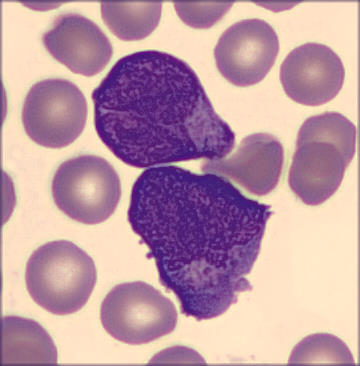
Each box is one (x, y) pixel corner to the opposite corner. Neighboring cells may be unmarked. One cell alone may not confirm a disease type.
Microscope photo of a blood film.
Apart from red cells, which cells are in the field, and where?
Acute promyelocytic leukemia (AML-M3) cell: (92, 50) to (232, 170)
Acute promyelocytic leukemia (AML-M3) cell: (126, 164) to (270, 320)